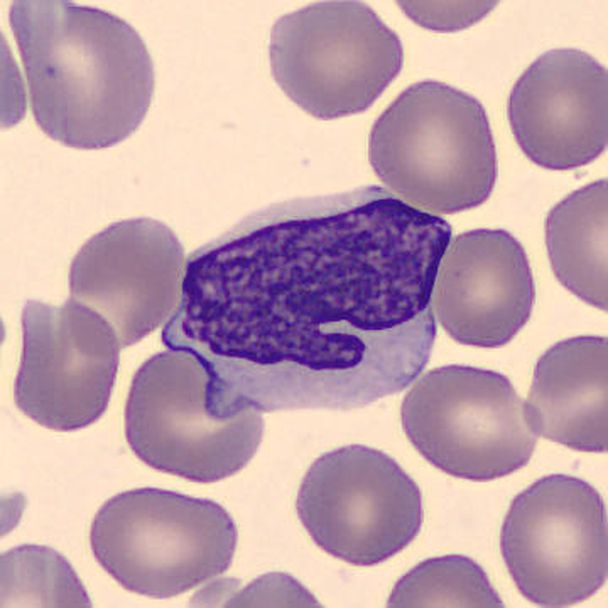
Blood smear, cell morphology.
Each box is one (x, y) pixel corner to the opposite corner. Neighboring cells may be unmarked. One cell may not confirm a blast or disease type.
(162, 183) to (458, 415): monocyte